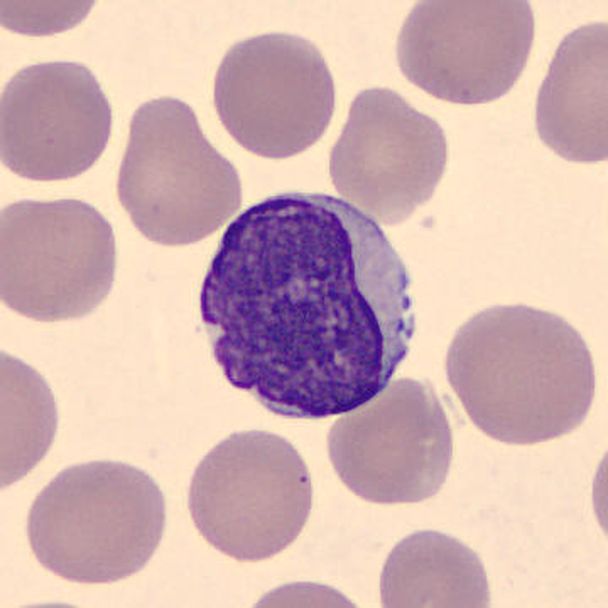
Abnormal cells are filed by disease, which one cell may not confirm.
Blood smear, cell morphology.
This is a lymphocyte.